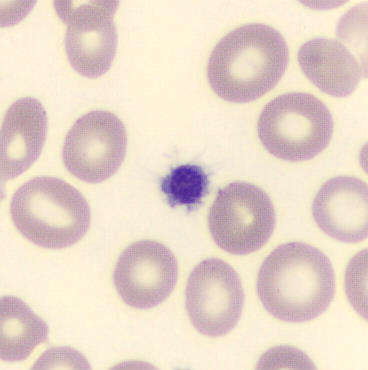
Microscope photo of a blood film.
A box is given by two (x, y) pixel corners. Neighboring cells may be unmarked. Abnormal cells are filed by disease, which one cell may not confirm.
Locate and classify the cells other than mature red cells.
Giant platelet: (155, 157)-(211, 215)